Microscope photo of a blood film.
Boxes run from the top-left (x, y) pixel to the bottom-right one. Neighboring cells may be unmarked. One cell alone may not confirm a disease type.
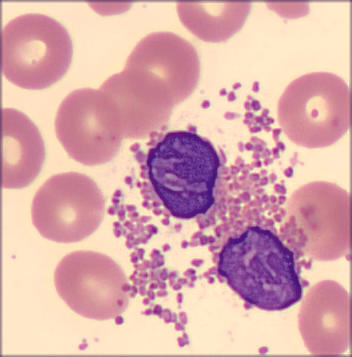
Eosinophil: (142, 127) to (226, 217)